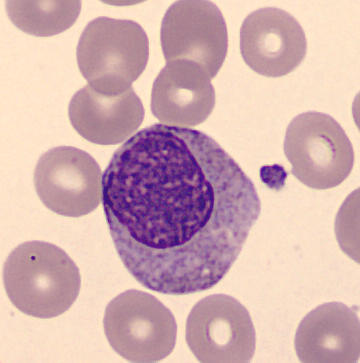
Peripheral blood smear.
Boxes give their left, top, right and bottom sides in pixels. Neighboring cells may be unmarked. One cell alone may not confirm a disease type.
Myelocyte: left=98, top=122, right=259, bottom=293